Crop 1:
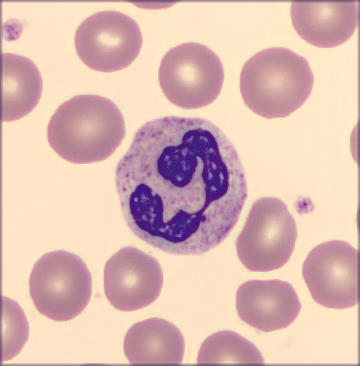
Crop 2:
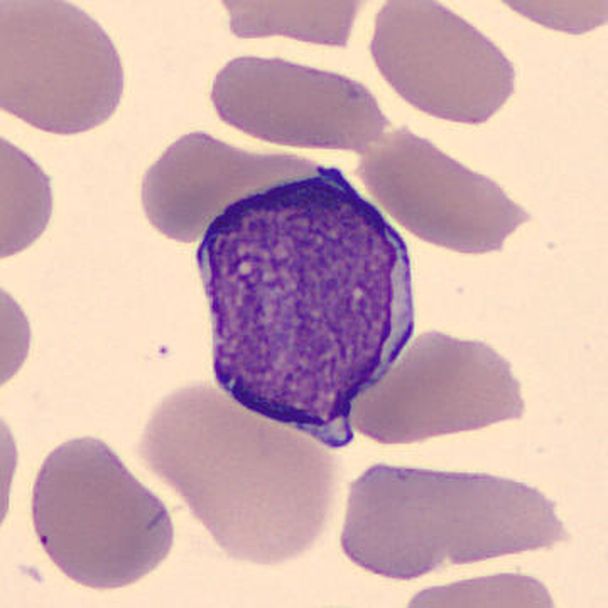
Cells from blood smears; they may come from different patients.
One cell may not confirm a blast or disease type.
Crop 1: neutrophil
Crop 2: lymphoblast